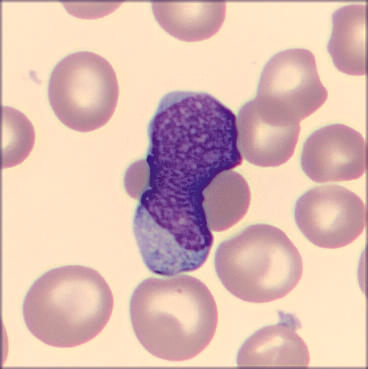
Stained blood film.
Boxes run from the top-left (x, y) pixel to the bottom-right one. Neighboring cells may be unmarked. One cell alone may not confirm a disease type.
Lymphoblast: (125, 88) to (249, 271)